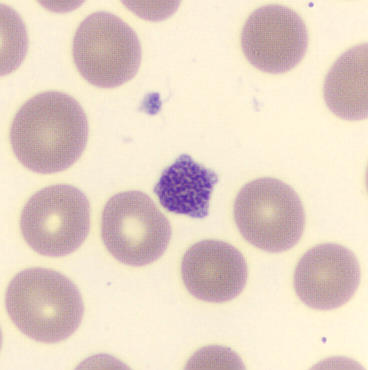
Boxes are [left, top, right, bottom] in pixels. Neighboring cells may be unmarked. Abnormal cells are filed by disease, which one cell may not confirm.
Stained blood film.
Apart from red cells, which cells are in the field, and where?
Giant platelet: [151, 155, 222, 219]